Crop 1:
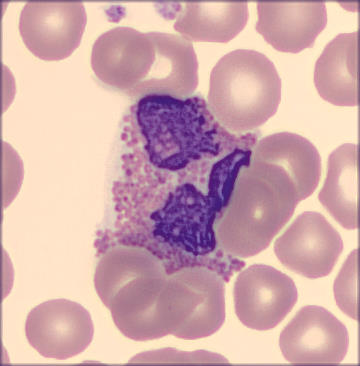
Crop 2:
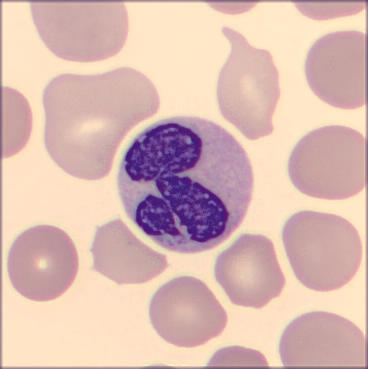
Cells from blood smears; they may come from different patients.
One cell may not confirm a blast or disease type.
Crop 1: eosinophil
Crop 2: neutrophil